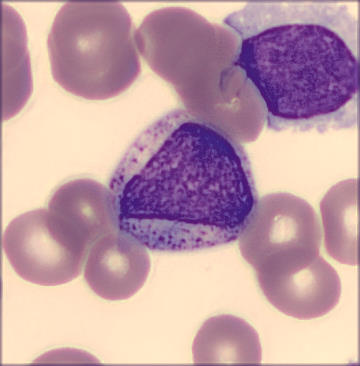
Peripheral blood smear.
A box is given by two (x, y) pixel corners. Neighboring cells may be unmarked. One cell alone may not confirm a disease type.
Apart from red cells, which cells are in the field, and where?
Myelocyte: (106, 108)-(258, 254)
Hyperbasophilic/activated lymphocyte: (215, 11)-(360, 118)